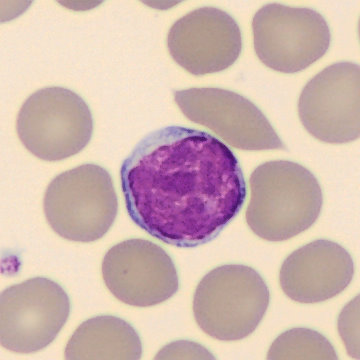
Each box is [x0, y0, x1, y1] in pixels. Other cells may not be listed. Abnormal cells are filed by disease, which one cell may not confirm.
Blood smear, cell morphology.
[118, 121, 249, 252]: chronic lymphocytic leukemia cell